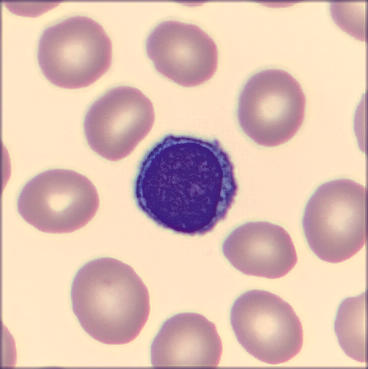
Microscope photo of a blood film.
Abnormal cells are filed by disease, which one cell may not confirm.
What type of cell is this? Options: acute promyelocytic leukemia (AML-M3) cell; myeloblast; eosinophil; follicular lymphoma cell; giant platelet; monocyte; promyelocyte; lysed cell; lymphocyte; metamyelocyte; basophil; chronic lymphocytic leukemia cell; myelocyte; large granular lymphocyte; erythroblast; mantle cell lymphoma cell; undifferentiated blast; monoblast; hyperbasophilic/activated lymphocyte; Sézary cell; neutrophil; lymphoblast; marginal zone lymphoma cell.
The cell is a lymphocyte.